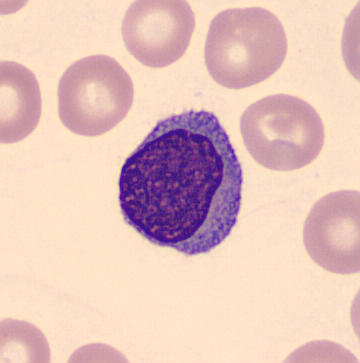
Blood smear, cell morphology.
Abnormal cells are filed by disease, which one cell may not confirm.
Cell type: marginal zone lymphoma cell.